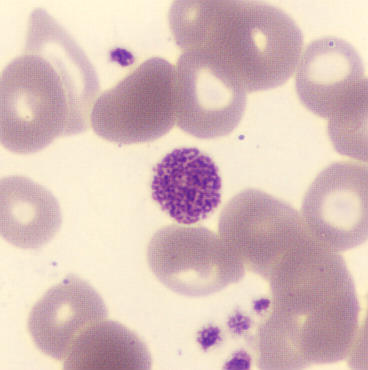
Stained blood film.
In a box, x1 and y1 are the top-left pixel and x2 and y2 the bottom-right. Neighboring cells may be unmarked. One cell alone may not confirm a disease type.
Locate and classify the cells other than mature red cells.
Giant platelet: x1=149 y1=146 x2=225 y2=224